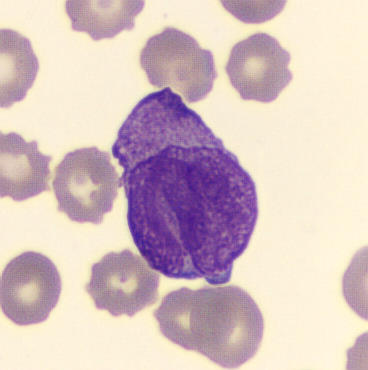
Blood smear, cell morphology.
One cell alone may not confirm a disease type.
Classified as an acute promyelocytic leukemia (AML-M3) cell.